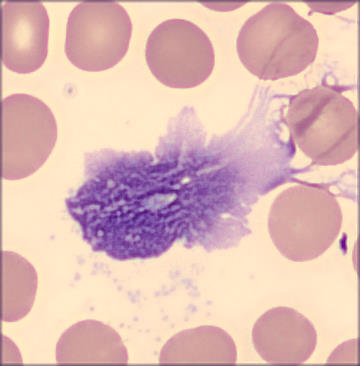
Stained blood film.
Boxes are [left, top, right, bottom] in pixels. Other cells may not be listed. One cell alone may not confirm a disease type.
Lysed cell: [65, 114, 279, 262]